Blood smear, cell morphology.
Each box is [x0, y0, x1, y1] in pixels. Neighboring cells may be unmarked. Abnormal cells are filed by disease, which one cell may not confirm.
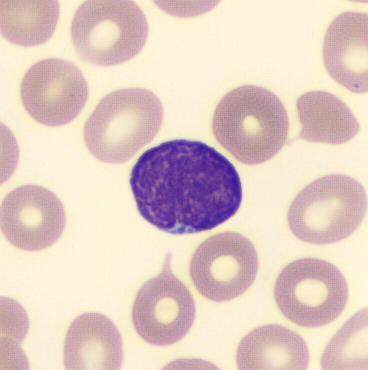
Mantle cell lymphoma cell: [128, 136, 243, 237]